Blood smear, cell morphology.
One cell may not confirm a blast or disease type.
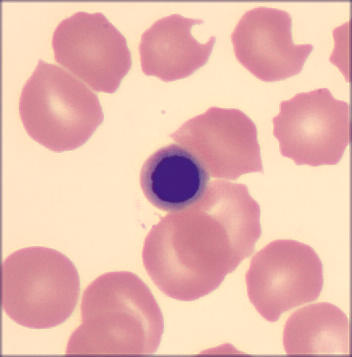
Erythroblast.